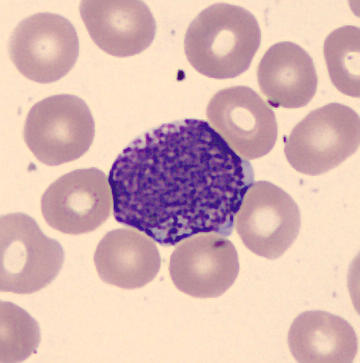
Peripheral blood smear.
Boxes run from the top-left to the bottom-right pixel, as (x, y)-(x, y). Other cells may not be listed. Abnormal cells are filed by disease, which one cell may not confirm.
(106, 117)-(252, 248): myelocyte